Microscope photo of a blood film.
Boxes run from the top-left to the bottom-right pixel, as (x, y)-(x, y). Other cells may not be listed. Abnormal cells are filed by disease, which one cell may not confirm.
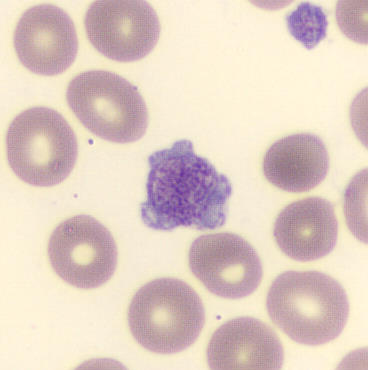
Giant platelet: (138, 138)-(232, 233)